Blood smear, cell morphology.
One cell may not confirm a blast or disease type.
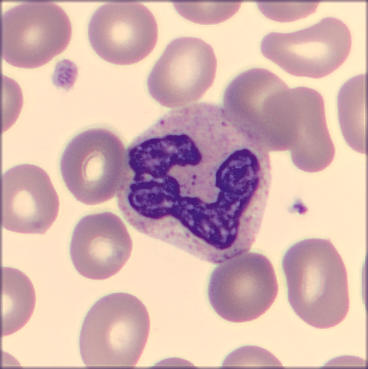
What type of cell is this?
Neutrophil.